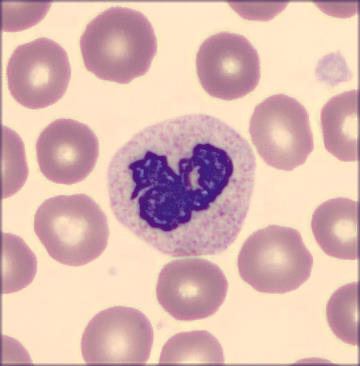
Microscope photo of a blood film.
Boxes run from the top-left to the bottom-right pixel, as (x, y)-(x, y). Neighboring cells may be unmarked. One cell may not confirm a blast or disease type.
(105, 113)-(256, 259): neutrophil